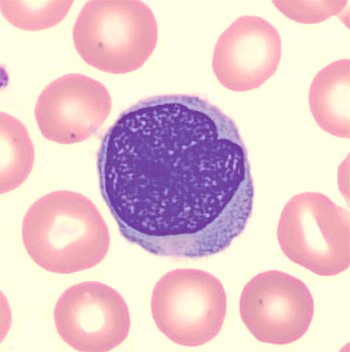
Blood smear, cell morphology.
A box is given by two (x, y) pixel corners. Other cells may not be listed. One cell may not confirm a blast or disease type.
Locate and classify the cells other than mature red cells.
Acute promyelocytic leukemia (AML-M3) cell: (82, 87)-(262, 262)